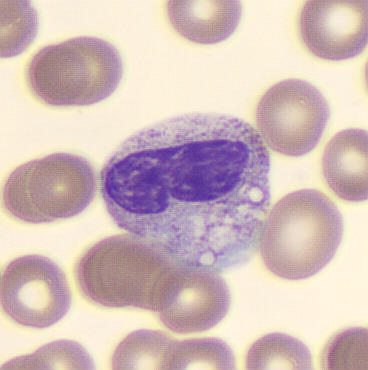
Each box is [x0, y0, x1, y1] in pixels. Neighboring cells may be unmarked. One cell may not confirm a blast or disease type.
Blood smear, cell morphology.
Metamyelocyte: [95, 106, 275, 276]